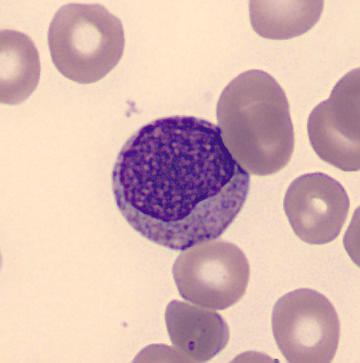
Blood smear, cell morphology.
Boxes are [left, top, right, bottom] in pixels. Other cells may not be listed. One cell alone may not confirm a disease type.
[109, 114, 251, 253]: myelocyte